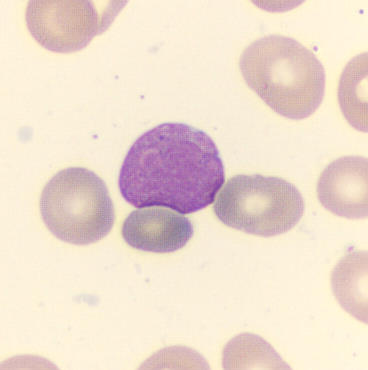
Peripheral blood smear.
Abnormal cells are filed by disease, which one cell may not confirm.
The cell is a lymphoblast.